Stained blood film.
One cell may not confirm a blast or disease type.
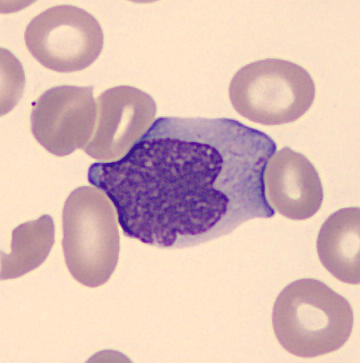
Cell type: hyperbasophilic/activated lymphocyte.